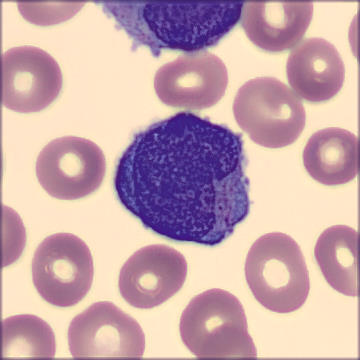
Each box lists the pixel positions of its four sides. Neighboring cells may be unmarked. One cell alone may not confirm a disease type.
Peripheral blood smear.
left=112, top=109, right=253, bottom=248: acute promyelocytic leukemia (AML-M3) cell